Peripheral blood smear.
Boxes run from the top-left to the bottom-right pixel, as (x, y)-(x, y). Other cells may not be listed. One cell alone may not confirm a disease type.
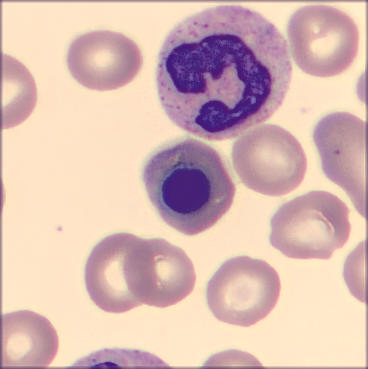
(139, 10)-(296, 145): neutrophil
(142, 138)-(233, 234): erythroblast